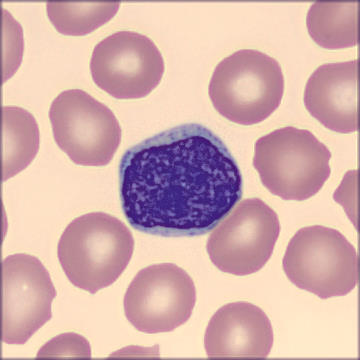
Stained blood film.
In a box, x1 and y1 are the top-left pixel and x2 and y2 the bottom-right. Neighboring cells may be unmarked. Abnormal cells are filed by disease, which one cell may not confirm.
Chronic lymphocytic leukemia cell: x1=119 y1=121 x2=244 y2=239